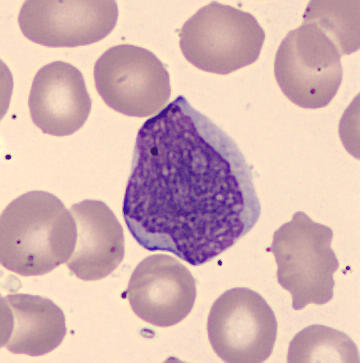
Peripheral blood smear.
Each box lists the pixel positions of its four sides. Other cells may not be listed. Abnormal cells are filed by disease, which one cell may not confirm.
Mantle cell lymphoma cell: left=119, top=96, right=260, bottom=267